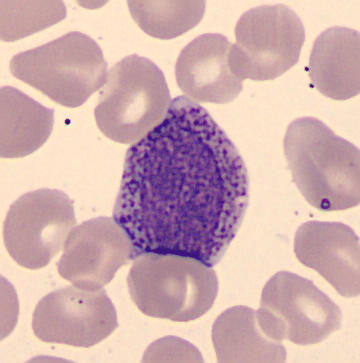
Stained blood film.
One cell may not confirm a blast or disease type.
Myelocyte.